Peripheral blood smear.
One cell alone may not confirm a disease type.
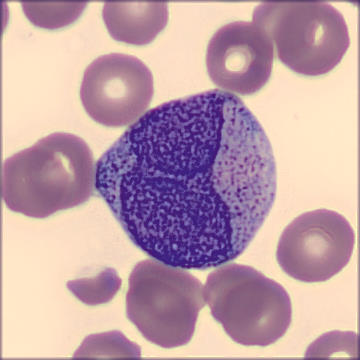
The cell is an acute promyelocytic leukemia (AML-M3) cell.